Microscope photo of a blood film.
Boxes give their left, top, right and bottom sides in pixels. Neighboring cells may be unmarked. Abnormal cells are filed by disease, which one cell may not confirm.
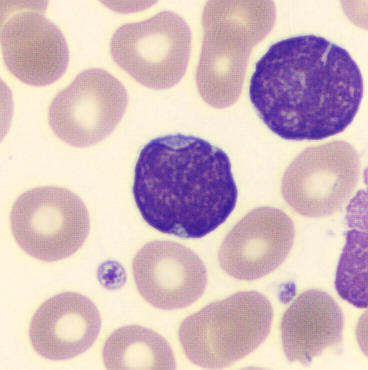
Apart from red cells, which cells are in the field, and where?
Mantle cell lymphoma cell: left=130, top=129, right=240, bottom=239
Mantle cell lymphoma cell: left=248, top=30, right=363, bottom=142